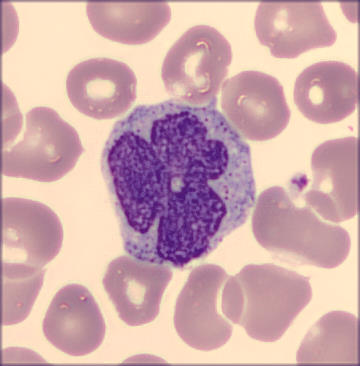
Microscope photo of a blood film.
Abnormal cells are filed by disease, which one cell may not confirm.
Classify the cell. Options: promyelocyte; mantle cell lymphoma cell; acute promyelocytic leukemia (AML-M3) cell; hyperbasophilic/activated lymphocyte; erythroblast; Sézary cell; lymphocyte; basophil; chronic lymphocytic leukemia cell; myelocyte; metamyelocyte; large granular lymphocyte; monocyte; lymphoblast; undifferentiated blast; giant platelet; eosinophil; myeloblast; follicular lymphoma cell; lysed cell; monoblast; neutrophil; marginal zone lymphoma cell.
This is a monocyte.